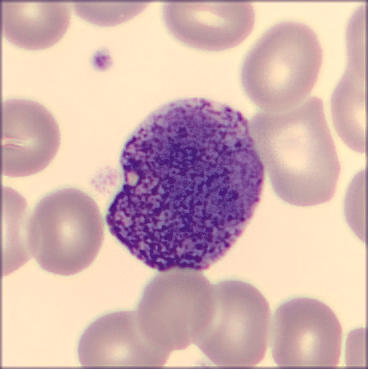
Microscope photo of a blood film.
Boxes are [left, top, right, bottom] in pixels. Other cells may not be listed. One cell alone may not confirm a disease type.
[104, 98, 265, 272]: basophil